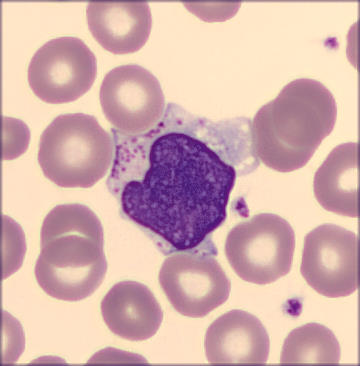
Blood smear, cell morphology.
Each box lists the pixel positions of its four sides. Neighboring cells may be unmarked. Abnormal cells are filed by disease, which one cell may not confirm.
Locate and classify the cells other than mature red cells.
Large granular lymphocyte: left=107, top=102, right=238, bottom=258